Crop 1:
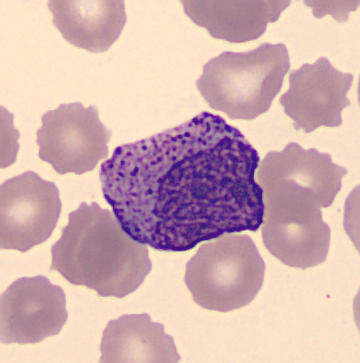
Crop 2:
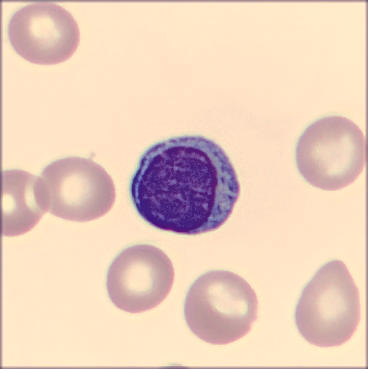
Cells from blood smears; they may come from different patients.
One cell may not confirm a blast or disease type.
Crop 1: myelocyte
Crop 2: large granular lymphocyte